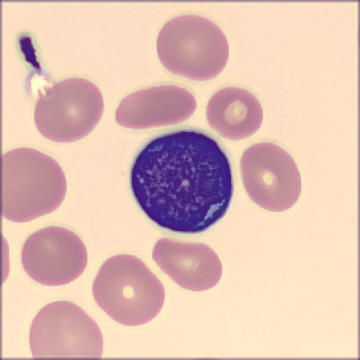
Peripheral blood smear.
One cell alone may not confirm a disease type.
Lymphoblast.